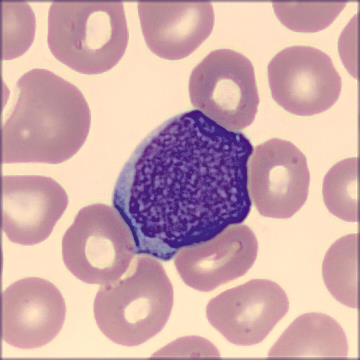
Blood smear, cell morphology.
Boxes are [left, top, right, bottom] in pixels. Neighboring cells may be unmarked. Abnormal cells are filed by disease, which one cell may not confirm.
[112, 109, 254, 261]: undifferentiated blast